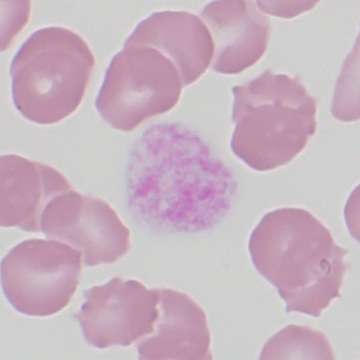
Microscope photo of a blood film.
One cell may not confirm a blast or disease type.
The cell is a giant platelet.